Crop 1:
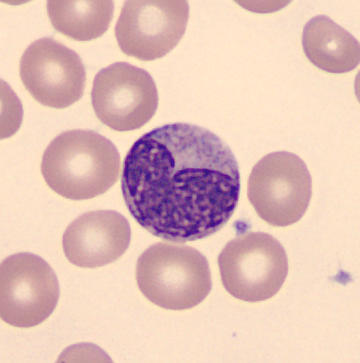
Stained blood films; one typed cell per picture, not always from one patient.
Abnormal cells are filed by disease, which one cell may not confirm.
Metamyelocyte.
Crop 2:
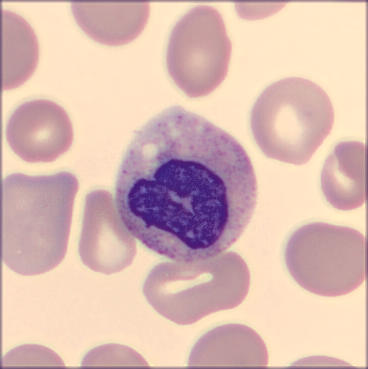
Hyperbasophilic/activated lymphocyte.